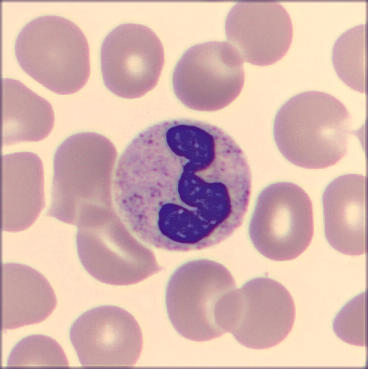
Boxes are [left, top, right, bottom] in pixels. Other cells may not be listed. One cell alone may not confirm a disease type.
Peripheral blood smear.
[112, 117, 251, 254]: neutrophil